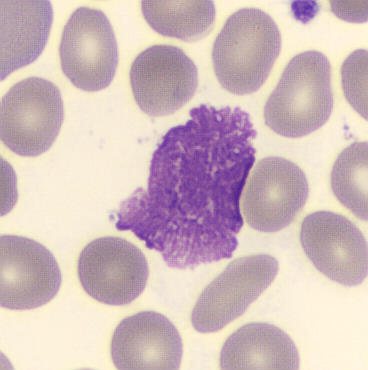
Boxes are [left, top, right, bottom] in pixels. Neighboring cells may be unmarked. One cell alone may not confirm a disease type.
Stained blood film.
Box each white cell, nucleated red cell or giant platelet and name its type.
Lysed cell: [115, 103, 260, 270]